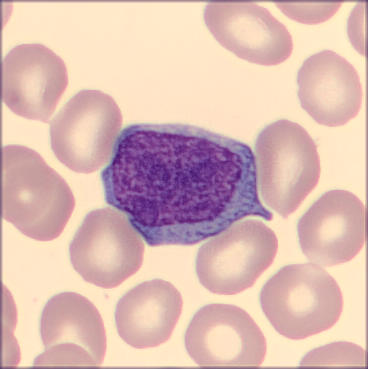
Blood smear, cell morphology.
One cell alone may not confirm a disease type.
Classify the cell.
This is a hyperbasophilic/activated lymphocyte.